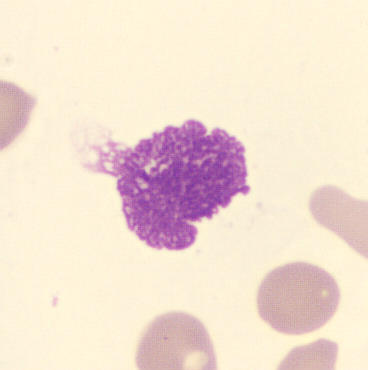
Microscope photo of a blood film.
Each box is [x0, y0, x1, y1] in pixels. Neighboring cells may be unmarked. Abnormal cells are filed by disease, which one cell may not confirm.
[112, 117, 252, 252]: lysed cell